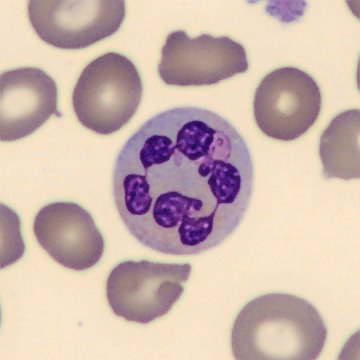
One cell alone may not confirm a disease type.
Stained blood film.
Neutrophil.